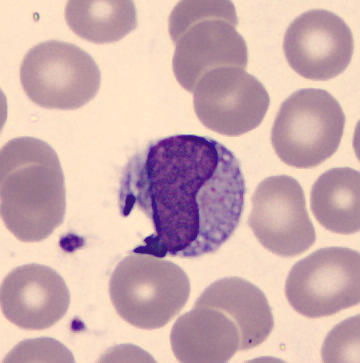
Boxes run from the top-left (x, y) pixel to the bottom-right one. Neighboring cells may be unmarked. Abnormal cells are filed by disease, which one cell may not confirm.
Blood smear, cell morphology.
(118, 131) to (247, 259): large granular lymphocyte